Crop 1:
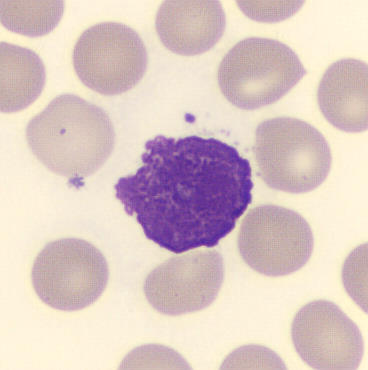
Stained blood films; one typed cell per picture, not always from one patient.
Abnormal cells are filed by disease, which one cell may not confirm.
Lysed cell.
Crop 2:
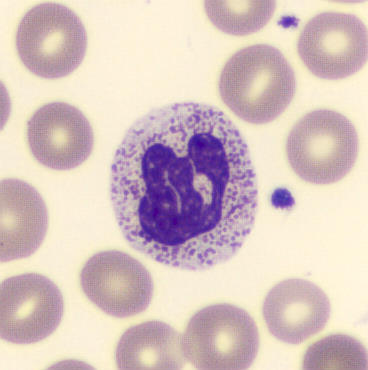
Neutrophil.
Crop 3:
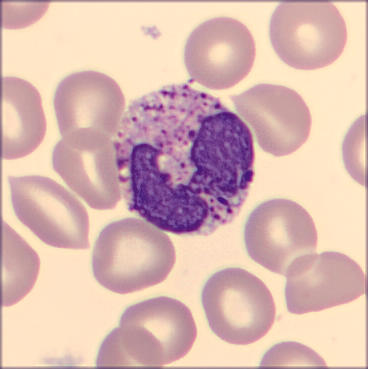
Basophil.
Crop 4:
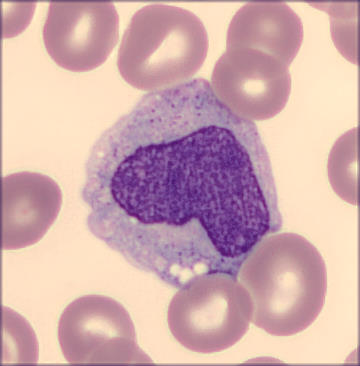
Monocyte.
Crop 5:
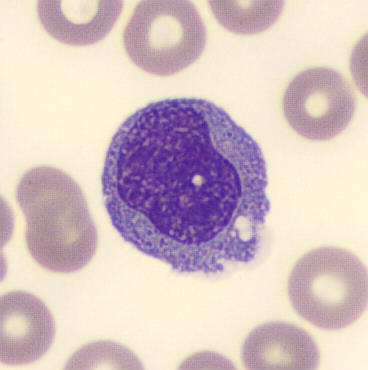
Monocyte.
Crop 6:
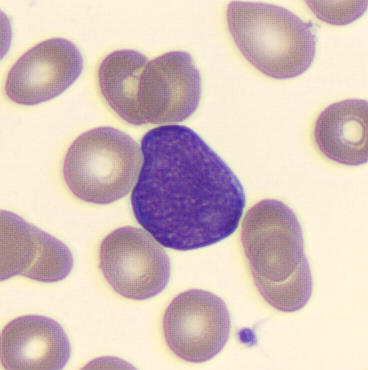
Lymphoblast.